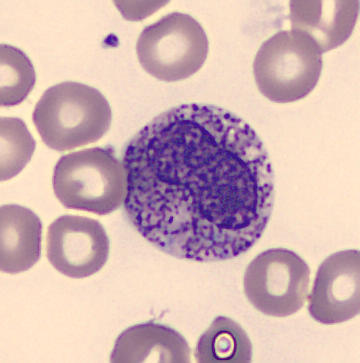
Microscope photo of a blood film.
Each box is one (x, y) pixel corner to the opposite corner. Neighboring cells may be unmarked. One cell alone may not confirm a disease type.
Metamyelocyte: (117, 99) to (275, 265)